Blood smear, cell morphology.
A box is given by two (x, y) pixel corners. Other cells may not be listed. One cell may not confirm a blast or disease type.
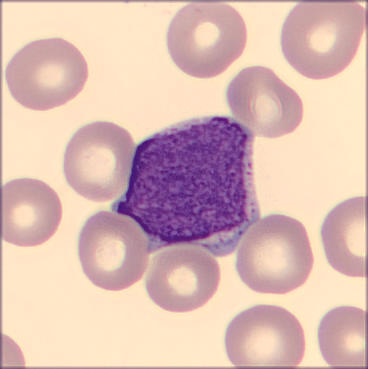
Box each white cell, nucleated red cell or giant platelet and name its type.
Undifferentiated blast: (118, 114)-(259, 258)